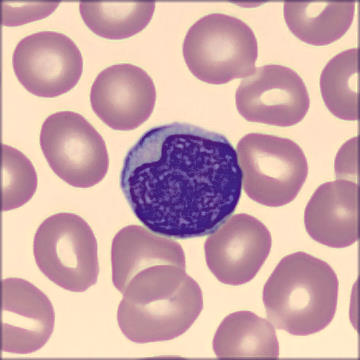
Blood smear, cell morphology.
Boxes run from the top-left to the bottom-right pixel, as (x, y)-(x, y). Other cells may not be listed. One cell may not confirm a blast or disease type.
Chronic lymphocytic leukemia cell: (119, 120)-(244, 240)